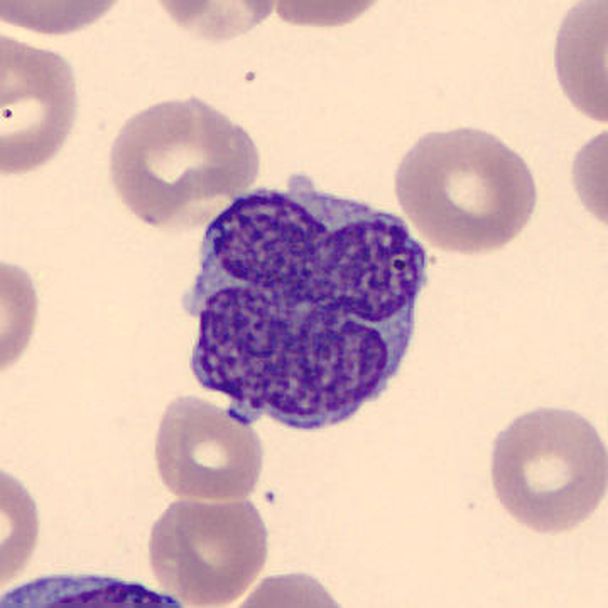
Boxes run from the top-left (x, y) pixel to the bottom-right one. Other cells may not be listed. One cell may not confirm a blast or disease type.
Peripheral blood smear.
Monoblast: (183, 172) to (430, 429)